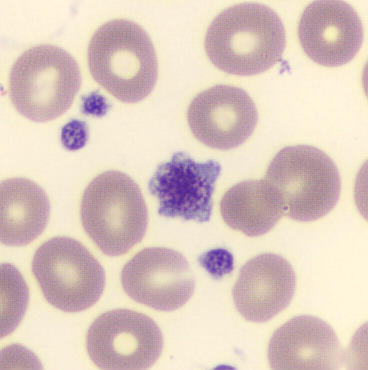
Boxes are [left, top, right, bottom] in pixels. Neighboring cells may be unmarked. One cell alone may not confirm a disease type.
Microscope photo of a blood film.
Giant platelet: [145, 150, 224, 223]